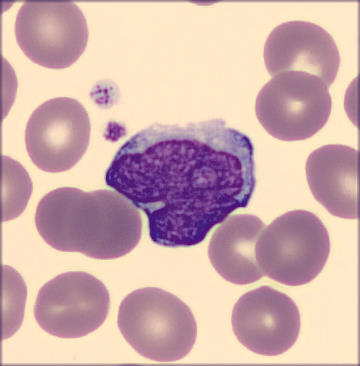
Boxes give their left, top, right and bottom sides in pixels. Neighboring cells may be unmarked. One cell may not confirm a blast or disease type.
Blood smear, cell morphology.
left=105, top=117, right=257, bottom=246: follicular lymphoma cell